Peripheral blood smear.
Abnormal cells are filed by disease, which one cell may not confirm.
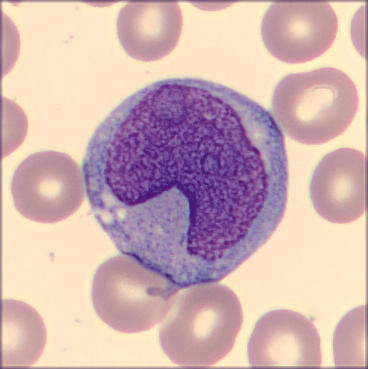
This is a monoblast.